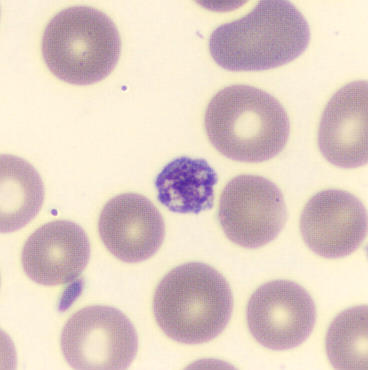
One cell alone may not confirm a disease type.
Stained blood film.
Cell type: giant platelet.